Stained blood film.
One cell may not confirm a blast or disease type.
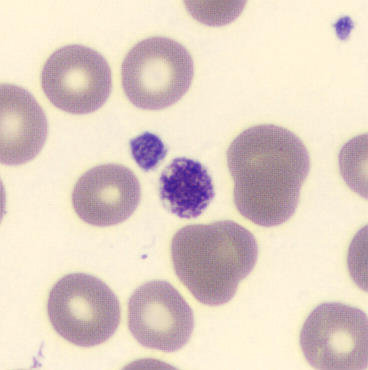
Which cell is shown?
This is a giant platelet.